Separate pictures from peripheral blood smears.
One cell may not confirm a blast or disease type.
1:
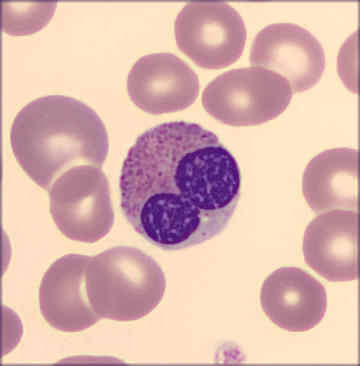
Eosinophil.
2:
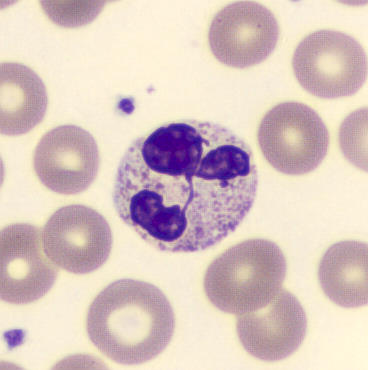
Neutrophil.
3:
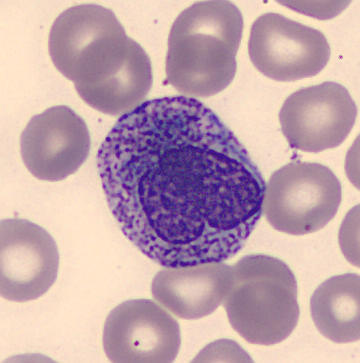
Metamyelocyte.
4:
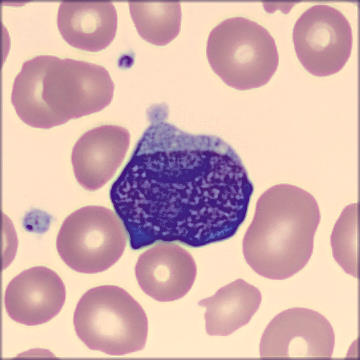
Lymphoblast.